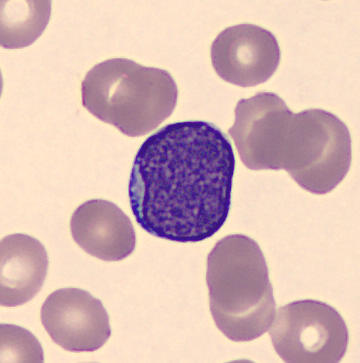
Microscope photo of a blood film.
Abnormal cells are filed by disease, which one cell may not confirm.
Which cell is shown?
Lymphoblast.